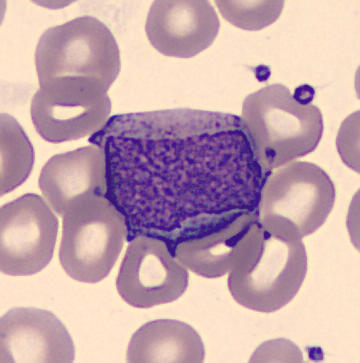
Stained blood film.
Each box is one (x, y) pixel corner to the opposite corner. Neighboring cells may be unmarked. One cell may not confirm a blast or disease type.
Promyelocyte: (90, 106) to (264, 271)